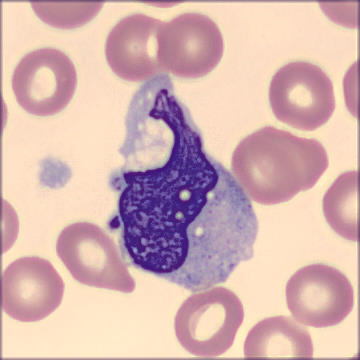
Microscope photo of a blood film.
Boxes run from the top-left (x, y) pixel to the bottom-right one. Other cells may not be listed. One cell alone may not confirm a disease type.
(108, 74) to (256, 292): monocyte